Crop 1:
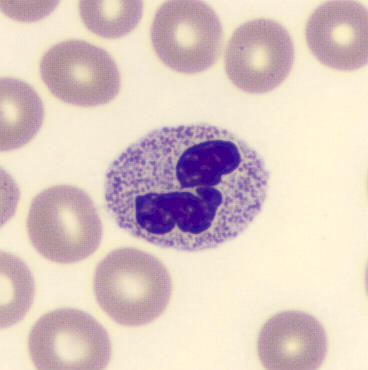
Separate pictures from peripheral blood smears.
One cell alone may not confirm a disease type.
Neutrophil.
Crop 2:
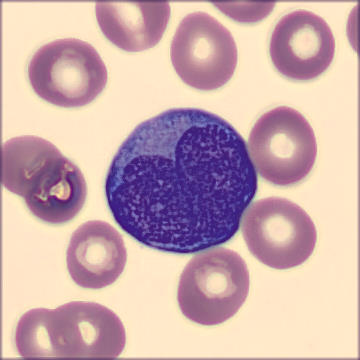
Acute promyelocytic leukemia (AML-M3) cell.
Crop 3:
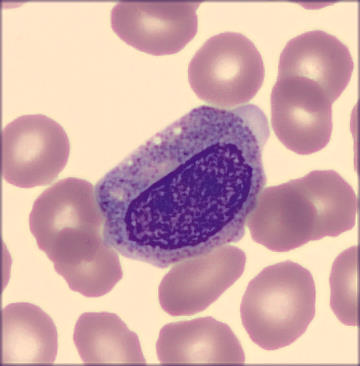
Myelocyte.
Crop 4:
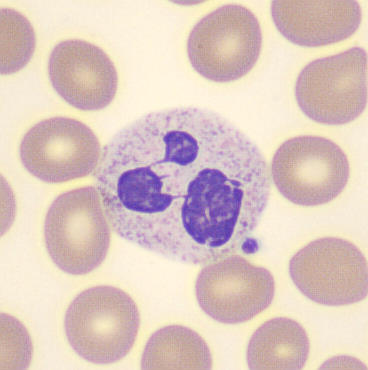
Neutrophil.